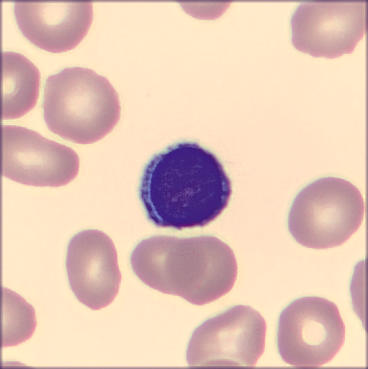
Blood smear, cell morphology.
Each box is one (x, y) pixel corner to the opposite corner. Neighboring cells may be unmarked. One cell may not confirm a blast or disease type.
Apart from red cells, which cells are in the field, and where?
Lymphocyte: (137, 138) to (232, 229)